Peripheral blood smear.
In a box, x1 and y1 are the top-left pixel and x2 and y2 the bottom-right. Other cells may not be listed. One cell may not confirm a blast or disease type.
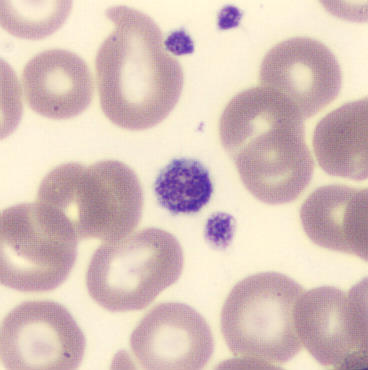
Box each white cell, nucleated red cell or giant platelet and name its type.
Giant platelet: x1=141 y1=142 x2=216 y2=207